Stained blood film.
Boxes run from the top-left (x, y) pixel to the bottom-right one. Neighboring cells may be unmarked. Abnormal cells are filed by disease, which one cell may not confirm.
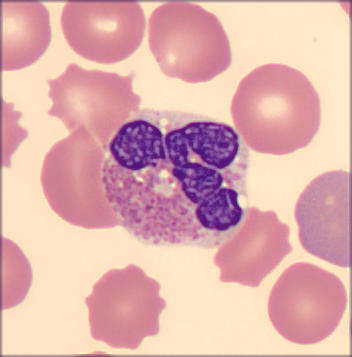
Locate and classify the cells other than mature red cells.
Eosinophil: (99, 103) to (250, 251)